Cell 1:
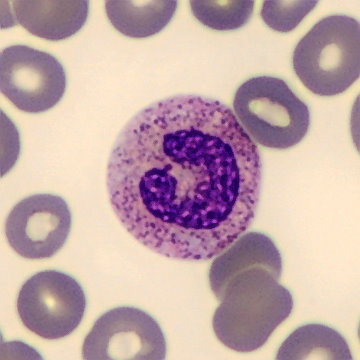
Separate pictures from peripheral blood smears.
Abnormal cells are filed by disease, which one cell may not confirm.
Neutrophil.
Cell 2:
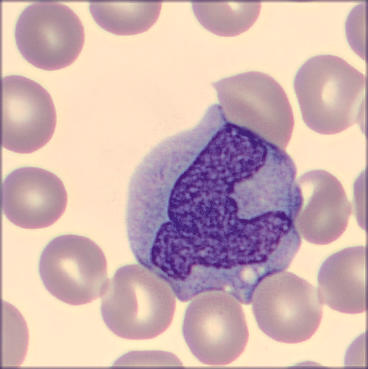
Monocyte.